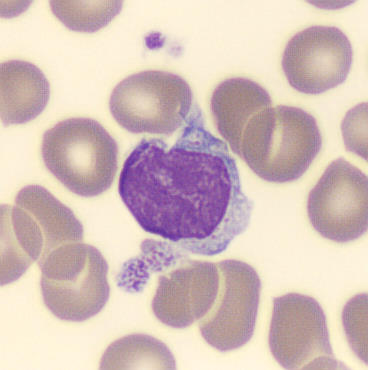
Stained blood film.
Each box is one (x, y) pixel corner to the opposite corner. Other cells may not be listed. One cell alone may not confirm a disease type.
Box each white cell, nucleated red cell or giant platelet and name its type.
Large granular lymphocyte: (116, 115) to (253, 261)